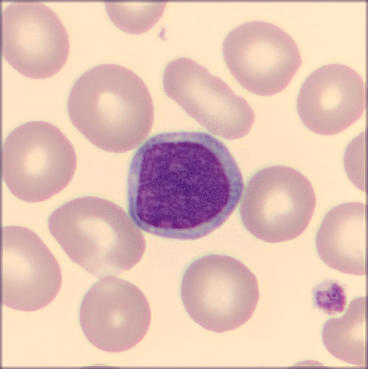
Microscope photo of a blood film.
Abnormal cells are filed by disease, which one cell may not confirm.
The cell is a lymphocyte.